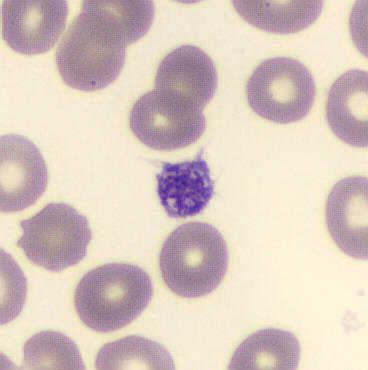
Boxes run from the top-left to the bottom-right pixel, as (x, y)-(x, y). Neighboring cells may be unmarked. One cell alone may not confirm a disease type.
Peripheral blood smear.
Giant platelet: (146, 142)-(236, 219)